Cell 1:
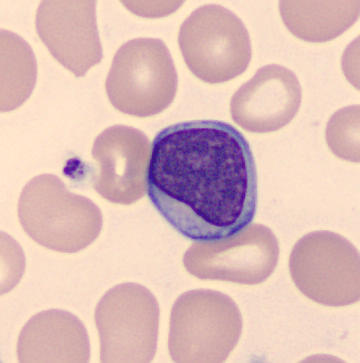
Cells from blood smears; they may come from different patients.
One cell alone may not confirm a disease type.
Hyperbasophilic/activated lymphocyte.
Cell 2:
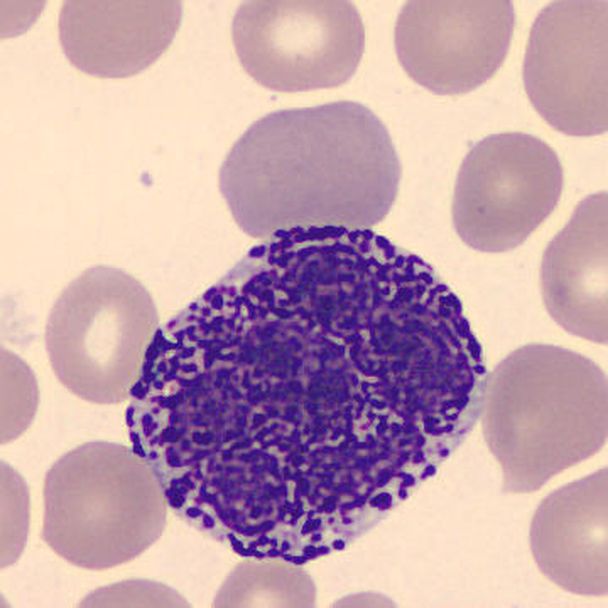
Basophil.